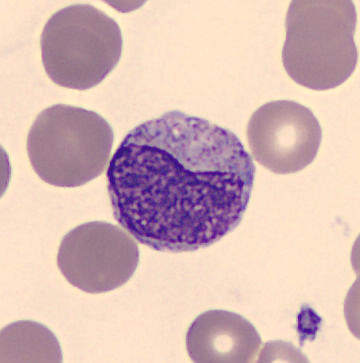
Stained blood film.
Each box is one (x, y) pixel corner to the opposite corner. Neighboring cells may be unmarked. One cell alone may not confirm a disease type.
Myelocyte: (103, 106) to (254, 254)